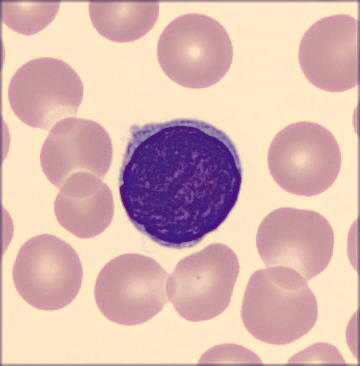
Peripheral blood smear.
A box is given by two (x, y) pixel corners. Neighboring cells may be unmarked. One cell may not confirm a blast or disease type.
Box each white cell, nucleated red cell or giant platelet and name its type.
Sézary cell: (117, 118)-(244, 248)